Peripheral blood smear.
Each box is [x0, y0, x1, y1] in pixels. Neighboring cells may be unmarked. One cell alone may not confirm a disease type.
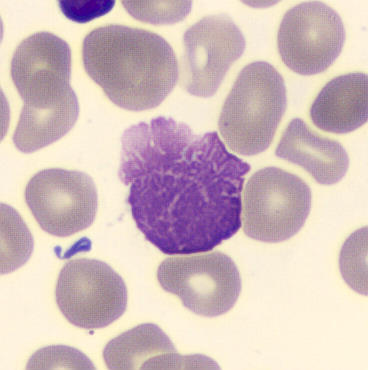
Lysed cell: [116, 116, 253, 259]